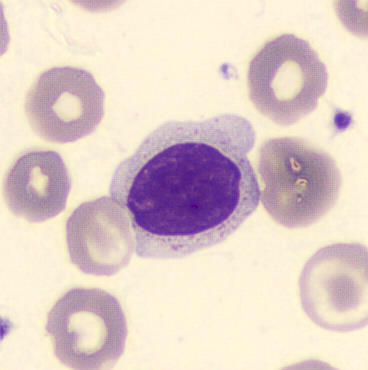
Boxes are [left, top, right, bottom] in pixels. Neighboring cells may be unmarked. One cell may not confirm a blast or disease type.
Stained blood film.
Lymphocyte: [114, 111, 266, 257]